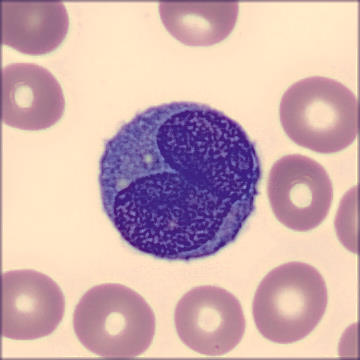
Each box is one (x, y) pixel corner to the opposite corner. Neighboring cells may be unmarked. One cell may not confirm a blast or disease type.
Peripheral blood smear.
(96, 98) to (262, 264): acute promyelocytic leukemia (AML-M3) cell